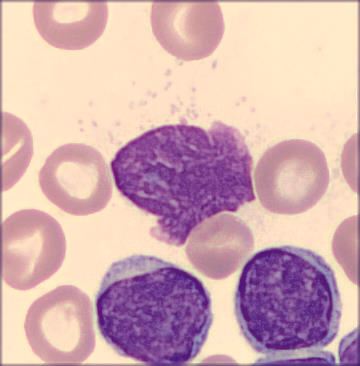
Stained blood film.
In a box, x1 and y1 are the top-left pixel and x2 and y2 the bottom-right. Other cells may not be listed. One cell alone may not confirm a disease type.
Chronic lymphocytic leukemia cell: x1=93 y1=250 x2=213 y2=366
Chronic lymphocytic leukemia cell: x1=232 y1=244 x2=344 y2=360
Chronic lymphocytic leukemia cell: x1=336 y1=322 x2=359 y2=366
3 cells are marked: chronic lymphocytic leukemia cell (3).